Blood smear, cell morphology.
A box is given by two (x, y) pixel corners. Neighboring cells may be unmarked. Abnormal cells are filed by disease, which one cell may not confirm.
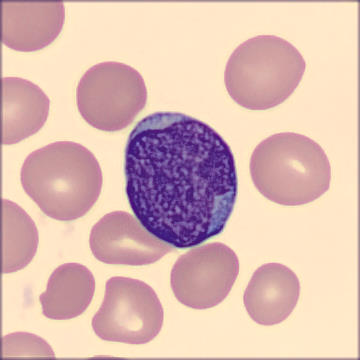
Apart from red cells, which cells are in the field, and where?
Undifferentiated blast: (122, 108)-(239, 248)